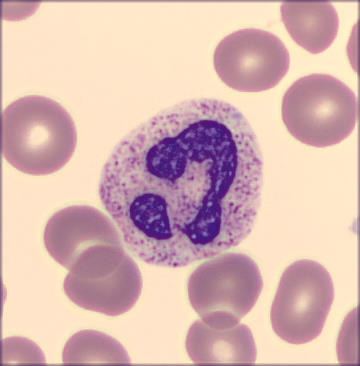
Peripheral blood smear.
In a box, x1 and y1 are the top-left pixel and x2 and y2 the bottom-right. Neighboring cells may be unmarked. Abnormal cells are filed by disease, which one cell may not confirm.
Neutrophil: x1=98 y1=97 x2=265 y2=269